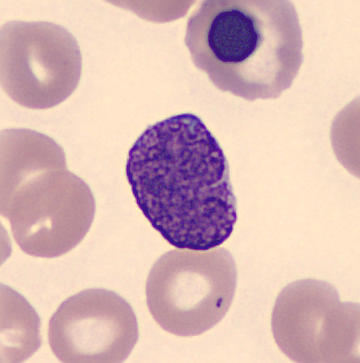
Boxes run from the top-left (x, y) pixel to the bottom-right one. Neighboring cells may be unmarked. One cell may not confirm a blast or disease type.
Microscope photo of a blood film.
Mantle cell lymphoma cell: (123, 112) to (239, 252)
Erythroblast: (177, 0) to (314, 80)